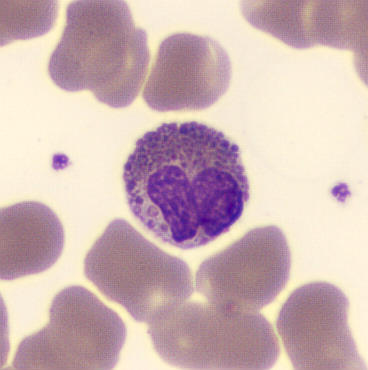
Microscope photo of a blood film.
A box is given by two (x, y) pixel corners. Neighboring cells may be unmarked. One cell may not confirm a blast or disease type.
Eosinophil: (121, 116)-(252, 252)